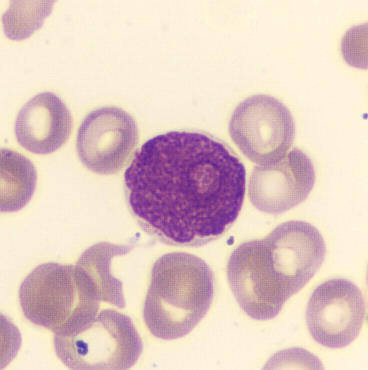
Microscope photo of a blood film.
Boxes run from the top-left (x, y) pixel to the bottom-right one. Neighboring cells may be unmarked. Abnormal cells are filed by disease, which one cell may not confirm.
(123, 126) to (248, 251): lymphoblast